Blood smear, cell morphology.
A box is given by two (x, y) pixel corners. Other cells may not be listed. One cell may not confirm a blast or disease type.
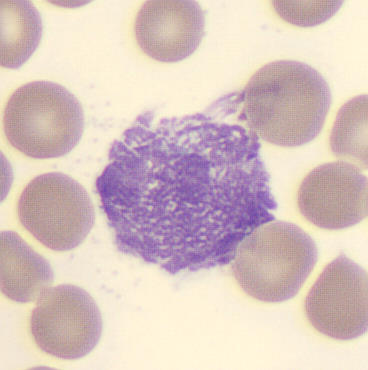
(92, 100)-(279, 278): lysed cell